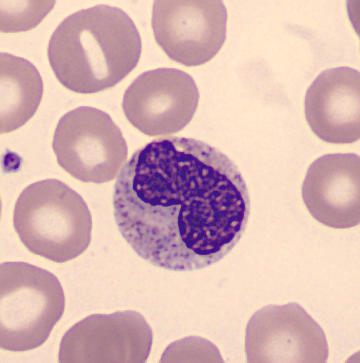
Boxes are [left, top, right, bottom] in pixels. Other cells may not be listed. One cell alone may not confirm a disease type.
Peripheral blood smear.
Metamyelocyte: [111, 134, 251, 274]